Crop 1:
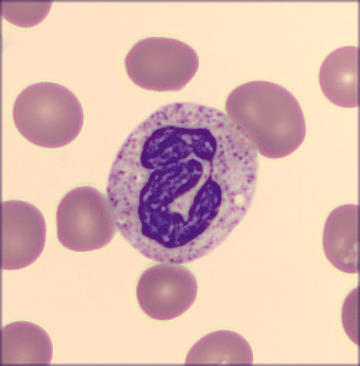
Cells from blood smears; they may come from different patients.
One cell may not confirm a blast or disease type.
Neutrophil.
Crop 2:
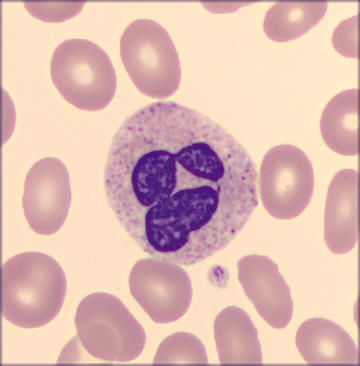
Neutrophil.
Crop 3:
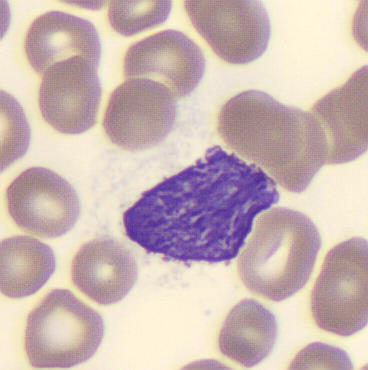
Lysed cell.
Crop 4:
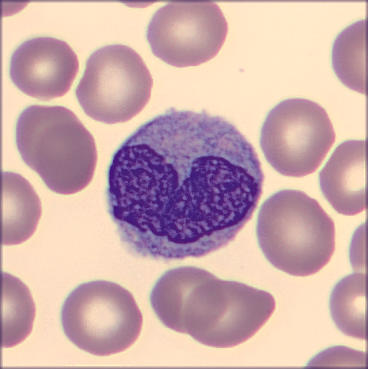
Monocyte.